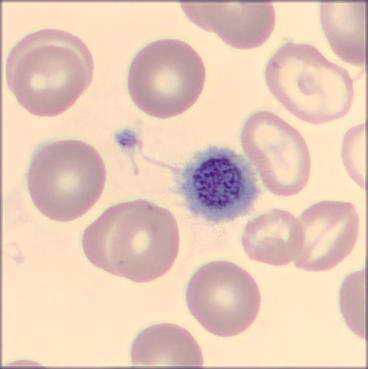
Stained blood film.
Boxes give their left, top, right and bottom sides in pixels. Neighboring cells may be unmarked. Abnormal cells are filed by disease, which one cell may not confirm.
Giant platelet: left=177, top=142, right=257, bottom=222